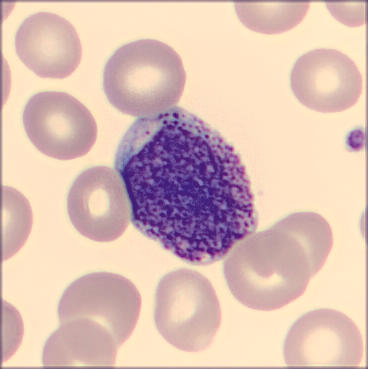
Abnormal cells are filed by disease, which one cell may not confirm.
Blood smear, cell morphology.
Classified as a myelocyte.